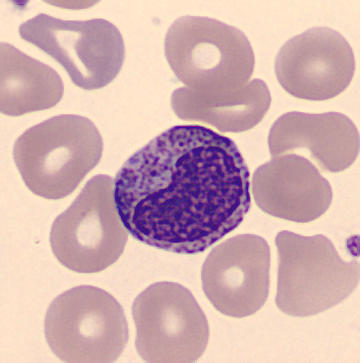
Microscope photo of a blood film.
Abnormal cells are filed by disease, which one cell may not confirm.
Metamyelocyte.